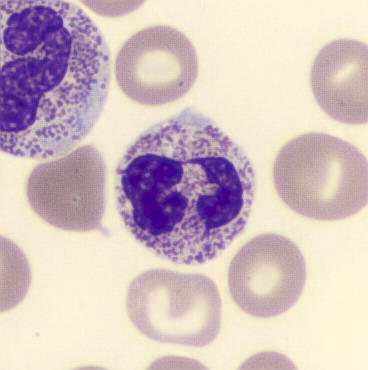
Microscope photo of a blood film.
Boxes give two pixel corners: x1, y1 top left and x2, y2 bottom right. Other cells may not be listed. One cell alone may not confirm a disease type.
Neutrophil: x1=112 y1=109 x2=258 y2=268